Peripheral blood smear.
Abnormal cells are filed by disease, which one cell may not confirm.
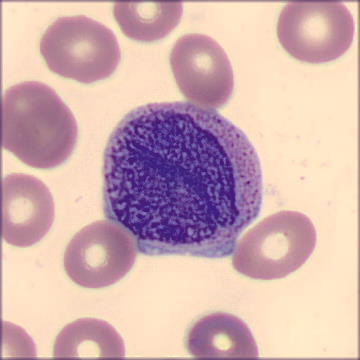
Classified as an acute promyelocytic leukemia (AML-M3) cell.